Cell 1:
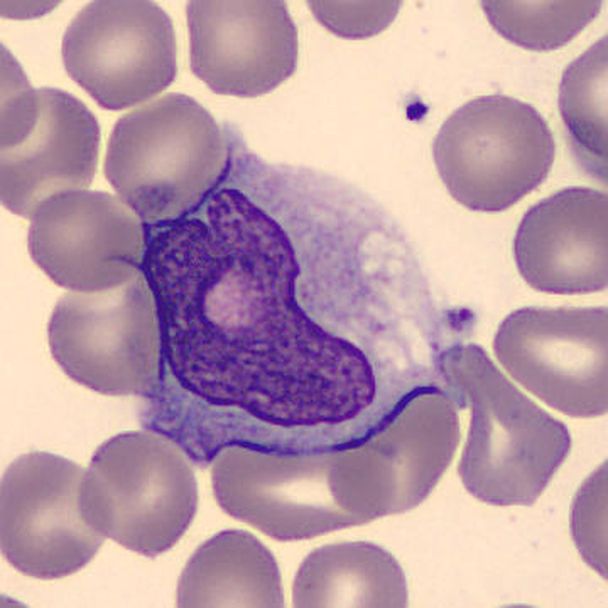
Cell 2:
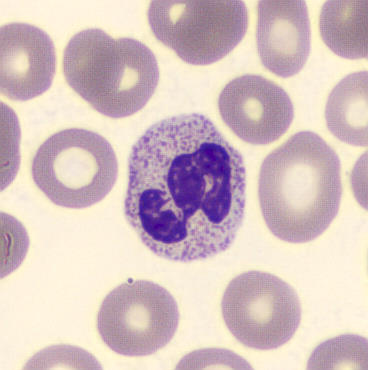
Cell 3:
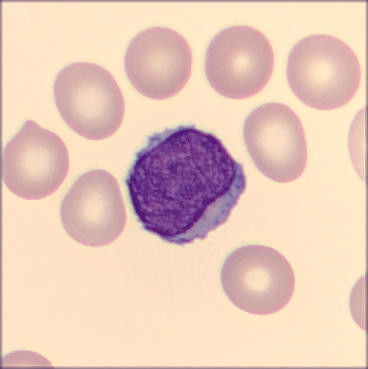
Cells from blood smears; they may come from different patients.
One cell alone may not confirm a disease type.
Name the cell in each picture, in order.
Cell 1: monocyte
Cell 2: neutrophil
Cell 3: marginal zone lymphoma cell